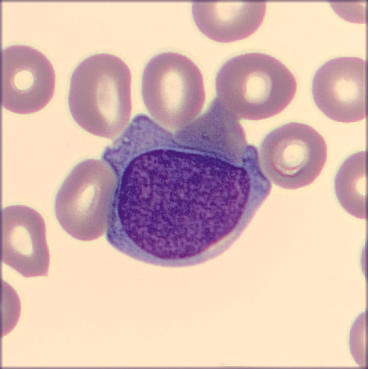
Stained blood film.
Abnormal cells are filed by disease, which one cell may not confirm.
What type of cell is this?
This is a myeloblast.